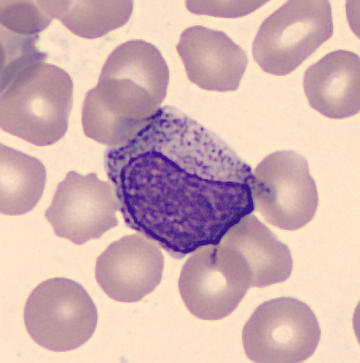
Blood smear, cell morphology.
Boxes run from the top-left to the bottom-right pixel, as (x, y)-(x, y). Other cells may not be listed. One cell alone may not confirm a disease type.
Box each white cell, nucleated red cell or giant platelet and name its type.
Myelocyte: (103, 103)-(254, 258)